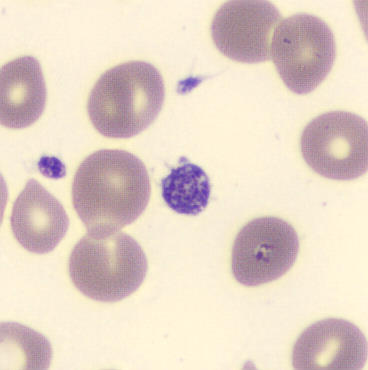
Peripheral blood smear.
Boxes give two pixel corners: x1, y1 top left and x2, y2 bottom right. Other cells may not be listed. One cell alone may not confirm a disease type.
x1=157 y1=157 x2=214 y2=218: giant platelet